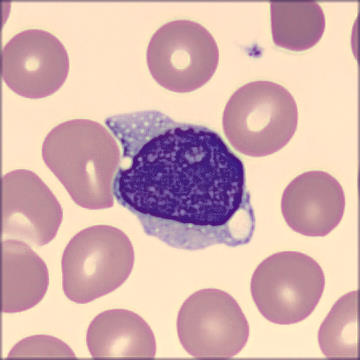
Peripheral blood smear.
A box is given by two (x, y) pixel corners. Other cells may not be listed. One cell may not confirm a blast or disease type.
(109, 110)-(254, 252): chronic lymphocytic leukemia cell